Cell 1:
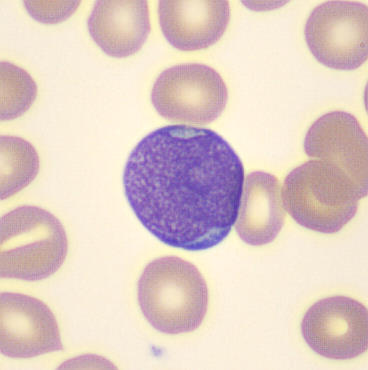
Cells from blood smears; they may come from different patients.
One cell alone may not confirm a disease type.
Undifferentiated blast.
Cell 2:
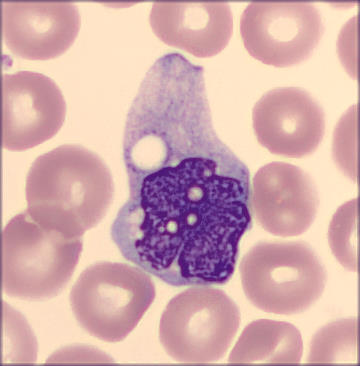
Monocyte.
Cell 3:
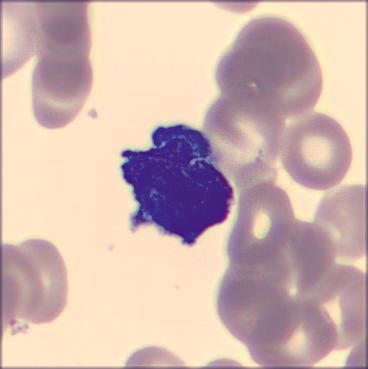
Acute promyelocytic leukemia (AML-M3) cell.
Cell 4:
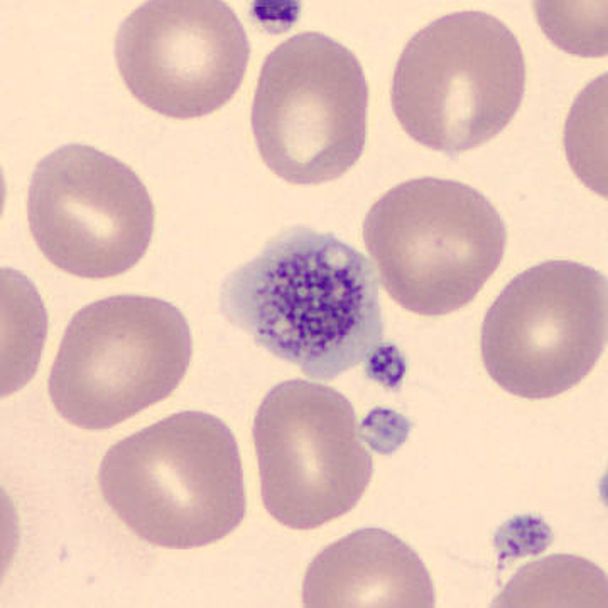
Giant platelet.